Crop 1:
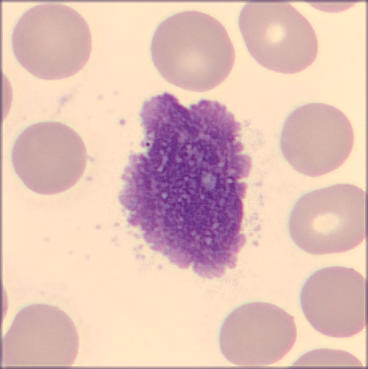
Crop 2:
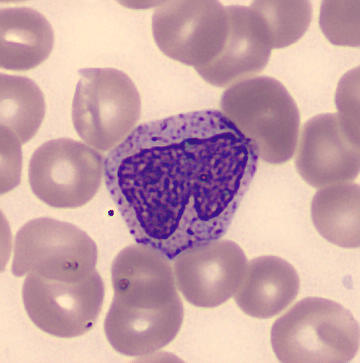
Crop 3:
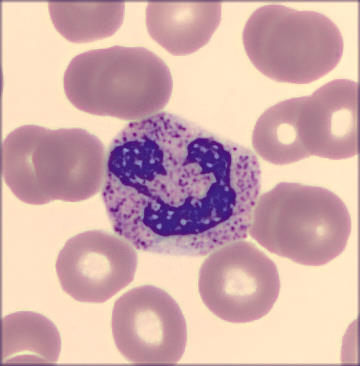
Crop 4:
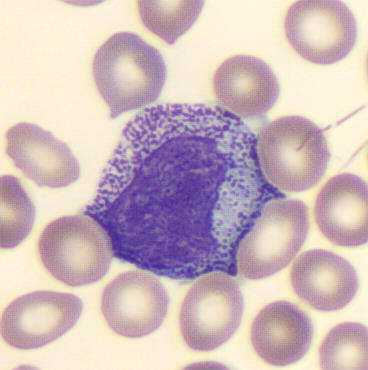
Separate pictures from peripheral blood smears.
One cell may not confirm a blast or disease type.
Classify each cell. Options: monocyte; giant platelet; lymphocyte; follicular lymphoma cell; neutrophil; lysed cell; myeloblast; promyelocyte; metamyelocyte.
Crop 1: lysed cell
Crop 2: metamyelocyte
Crop 3: neutrophil
Crop 4: promyelocyte